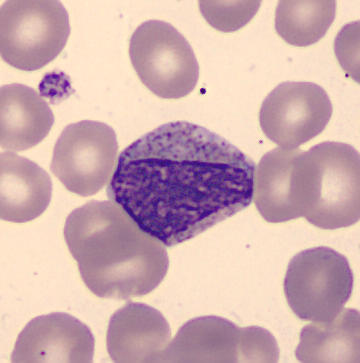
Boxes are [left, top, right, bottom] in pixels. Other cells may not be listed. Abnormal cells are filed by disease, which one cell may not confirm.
Blood smear, cell morphology.
Myelocyte: [107, 118, 255, 248]